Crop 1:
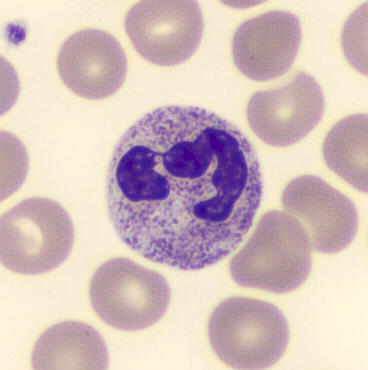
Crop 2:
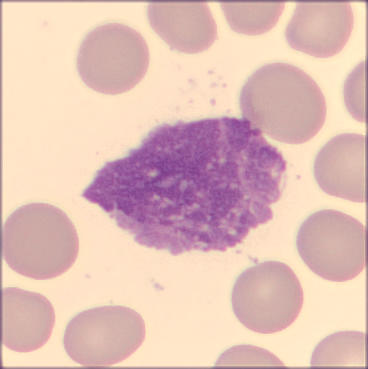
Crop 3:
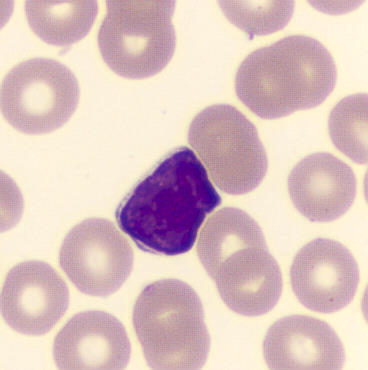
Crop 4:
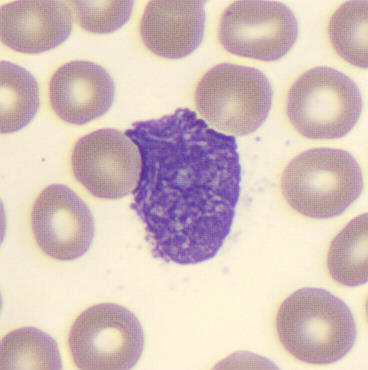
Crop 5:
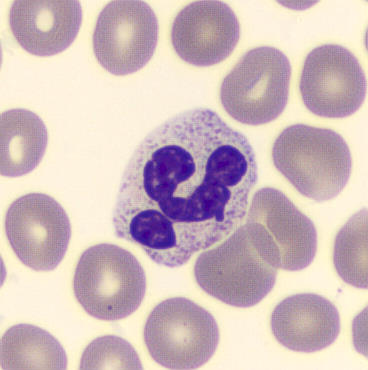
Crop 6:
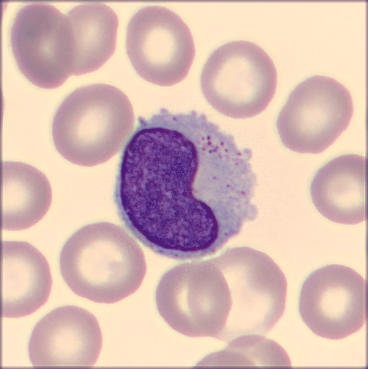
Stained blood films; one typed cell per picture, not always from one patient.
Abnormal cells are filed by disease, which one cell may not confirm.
Crop 1: neutrophil
Crop 2: lysed cell
Crop 3: follicular lymphoma cell
Crop 4: lysed cell
Crop 5: neutrophil
Crop 6: large granular lymphocyte